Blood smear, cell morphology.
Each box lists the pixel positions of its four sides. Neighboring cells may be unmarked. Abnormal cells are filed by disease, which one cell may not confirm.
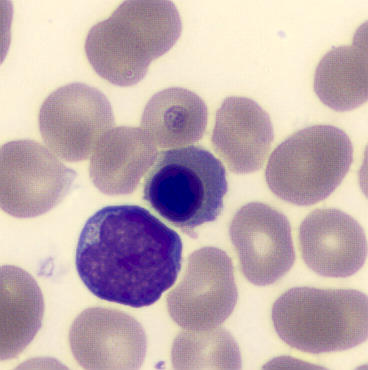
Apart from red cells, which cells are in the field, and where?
Erythroblast: left=141, top=145, right=229, bottom=229